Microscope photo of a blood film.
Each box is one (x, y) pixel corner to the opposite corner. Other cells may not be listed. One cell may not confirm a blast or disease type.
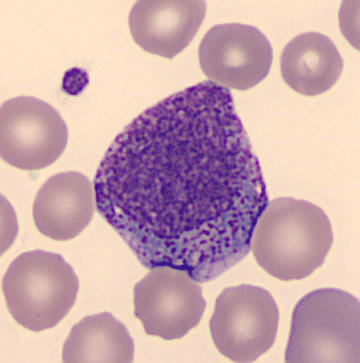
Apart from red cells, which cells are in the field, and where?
Promyelocyte: (91, 81) to (263, 286)